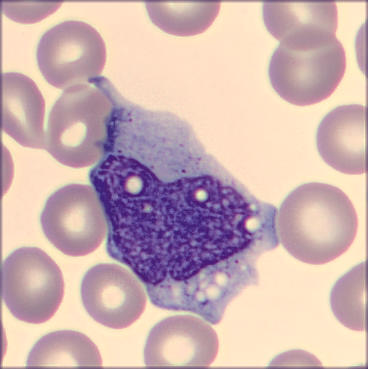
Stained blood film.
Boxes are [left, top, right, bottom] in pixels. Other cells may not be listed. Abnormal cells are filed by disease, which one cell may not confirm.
Monocyte: [87, 101, 275, 325]